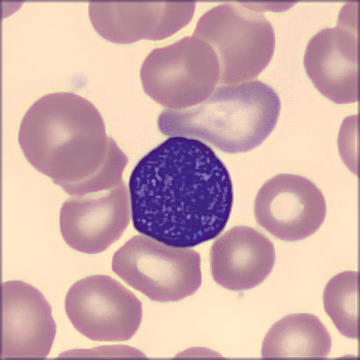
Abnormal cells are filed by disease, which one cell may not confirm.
Peripheral blood smear.
Undifferentiated blast.